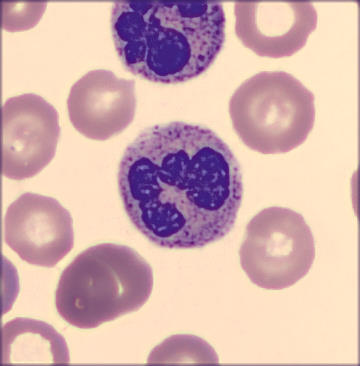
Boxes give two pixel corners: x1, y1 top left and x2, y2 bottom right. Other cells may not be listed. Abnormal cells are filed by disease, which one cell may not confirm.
Stained blood film.
x1=116 y1=119 x2=245 y2=251: neutrophil